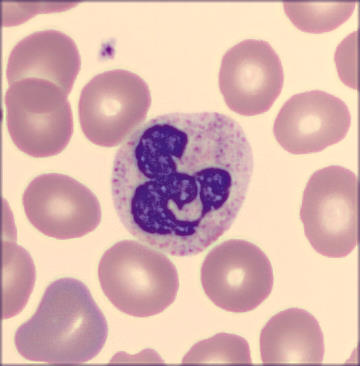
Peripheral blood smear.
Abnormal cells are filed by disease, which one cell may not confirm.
Neutrophil.